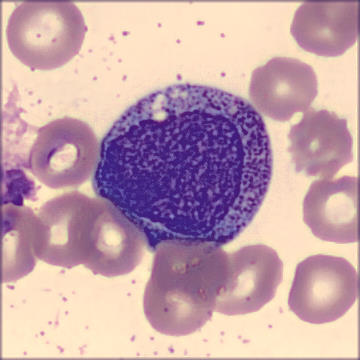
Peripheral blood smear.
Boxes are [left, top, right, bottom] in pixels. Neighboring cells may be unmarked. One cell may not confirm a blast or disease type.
Promyelocyte: [90, 79, 276, 251]